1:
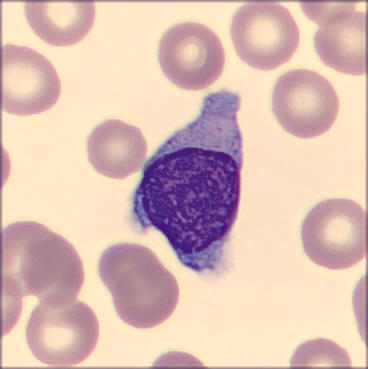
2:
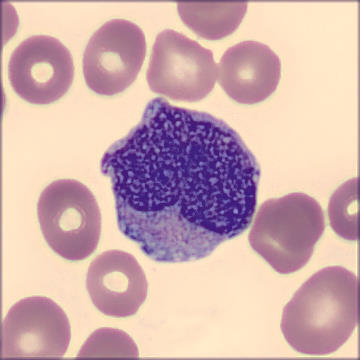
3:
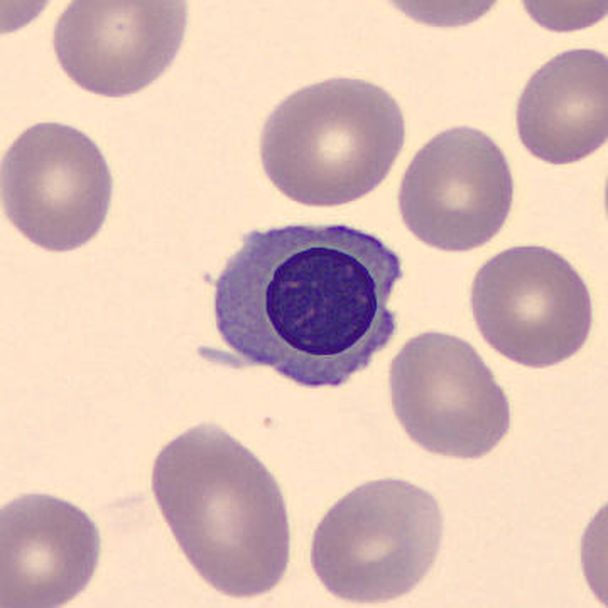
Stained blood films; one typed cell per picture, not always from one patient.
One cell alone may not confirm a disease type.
1: lymphocyte
2: acute promyelocytic leukemia (AML-M3) cell
3: erythroblast